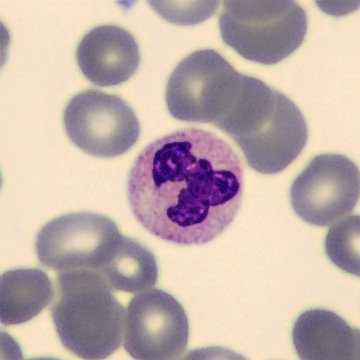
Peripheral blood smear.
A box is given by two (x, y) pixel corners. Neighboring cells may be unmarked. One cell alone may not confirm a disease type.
Neutrophil: (126, 124)-(245, 248)